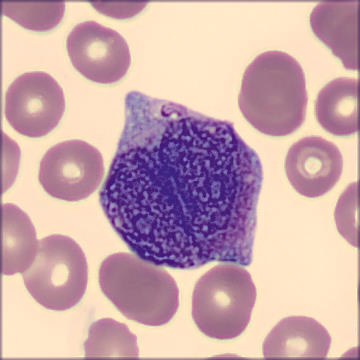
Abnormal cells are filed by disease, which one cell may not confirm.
Stained blood film.
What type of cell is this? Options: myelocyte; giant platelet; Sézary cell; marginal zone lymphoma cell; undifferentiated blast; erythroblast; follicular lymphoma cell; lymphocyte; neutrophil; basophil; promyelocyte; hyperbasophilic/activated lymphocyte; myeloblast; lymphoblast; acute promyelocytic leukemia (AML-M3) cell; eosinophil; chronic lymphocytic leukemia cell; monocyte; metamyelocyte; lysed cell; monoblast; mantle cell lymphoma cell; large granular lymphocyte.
Acute promyelocytic leukemia (AML-M3) cell.